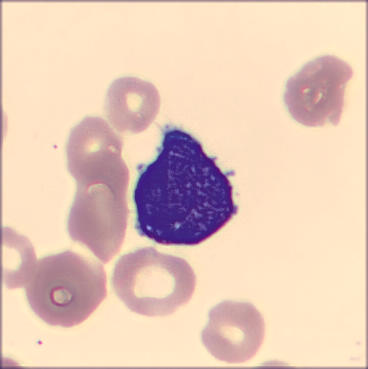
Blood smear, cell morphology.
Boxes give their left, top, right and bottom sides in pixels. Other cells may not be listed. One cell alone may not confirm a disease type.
left=130, top=124, right=237, bottom=248: lymphoblast